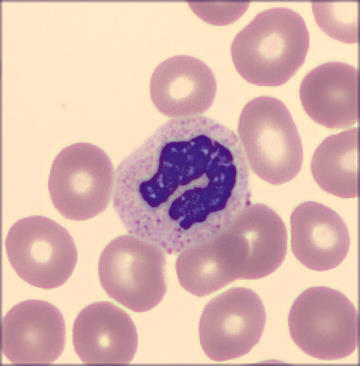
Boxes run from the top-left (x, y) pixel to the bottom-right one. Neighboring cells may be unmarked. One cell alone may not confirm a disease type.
Stained blood film.
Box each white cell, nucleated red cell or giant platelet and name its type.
Neutrophil: (111, 115) to (251, 257)